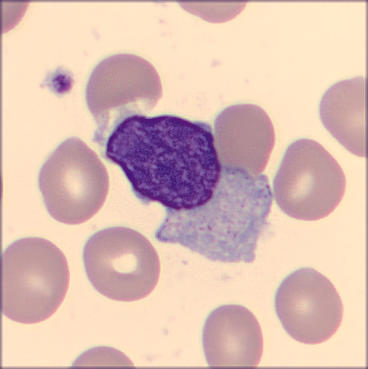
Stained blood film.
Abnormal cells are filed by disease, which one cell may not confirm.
The cell is a lymphocyte.